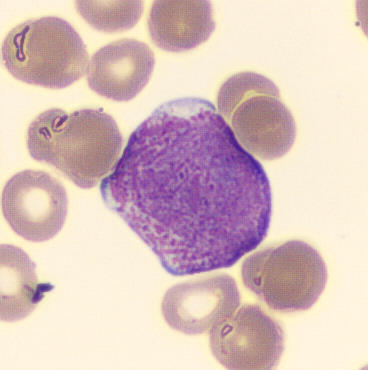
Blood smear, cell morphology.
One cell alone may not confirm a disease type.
The cell is an acute promyelocytic leukemia (AML-M3) cell.